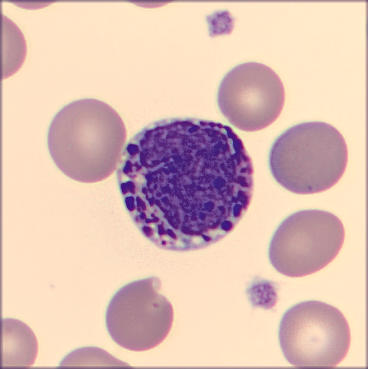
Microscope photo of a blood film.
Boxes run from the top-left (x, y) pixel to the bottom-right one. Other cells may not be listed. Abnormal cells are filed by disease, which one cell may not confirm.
(117, 114) to (255, 253): basophil